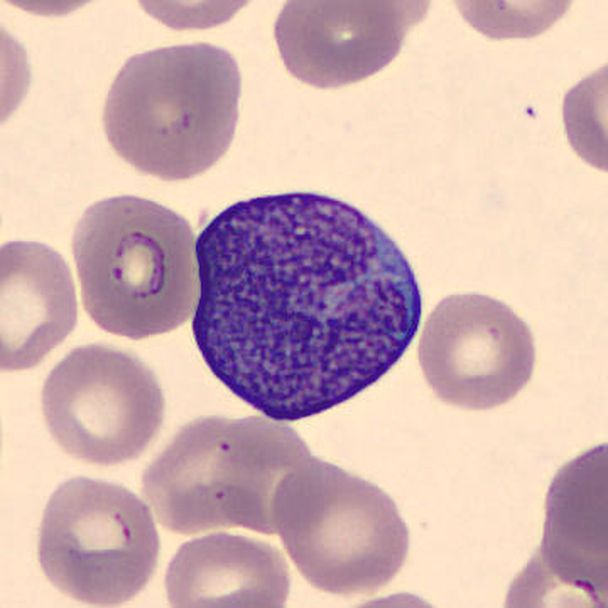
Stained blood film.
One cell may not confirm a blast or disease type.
Classified as a myeloblast.